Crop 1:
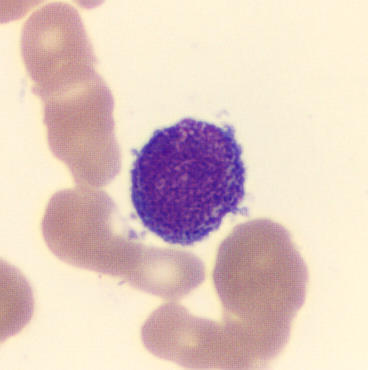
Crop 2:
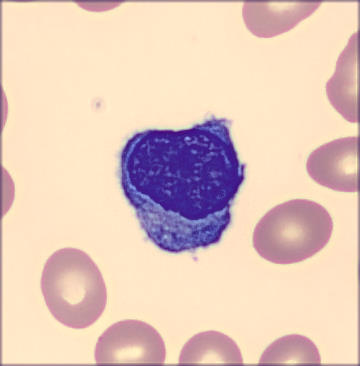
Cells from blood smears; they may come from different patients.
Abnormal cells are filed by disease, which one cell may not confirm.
Crop 1: acute promyelocytic leukemia (AML-M3) cell
Crop 2: hyperbasophilic/activated lymphocyte